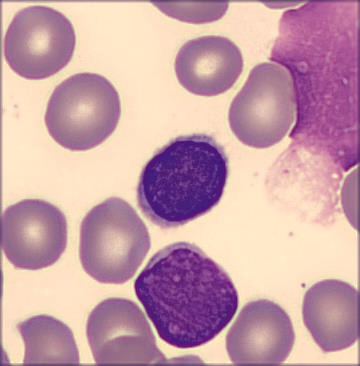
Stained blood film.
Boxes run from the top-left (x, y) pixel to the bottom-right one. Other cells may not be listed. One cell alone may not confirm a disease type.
(135, 131) to (229, 227): follicular lymphoma cell
(135, 241) to (237, 349): follicular lymphoma cell
(254, 3) to (360, 187): lysed cell
3 cells are marked: follicular lymphoma cell (2) and lysed cell (1).